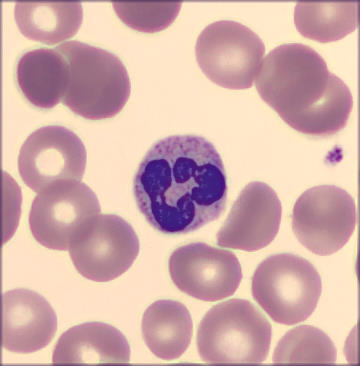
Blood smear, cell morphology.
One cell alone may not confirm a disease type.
Neutrophil.